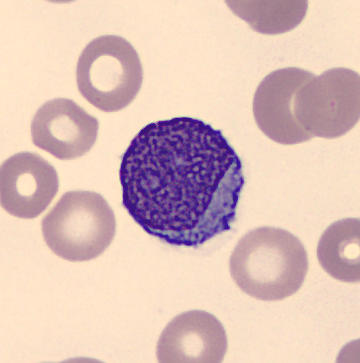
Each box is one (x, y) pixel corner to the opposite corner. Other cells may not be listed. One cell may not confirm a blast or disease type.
Microscope photo of a blood film.
Myeloblast: (117, 114) to (246, 251)